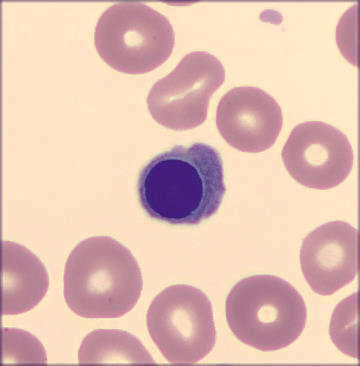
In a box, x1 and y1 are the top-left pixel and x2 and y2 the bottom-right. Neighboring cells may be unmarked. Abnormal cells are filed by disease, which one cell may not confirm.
Blood smear, cell morphology.
Erythroblast: x1=134 y1=141 x2=228 y2=225